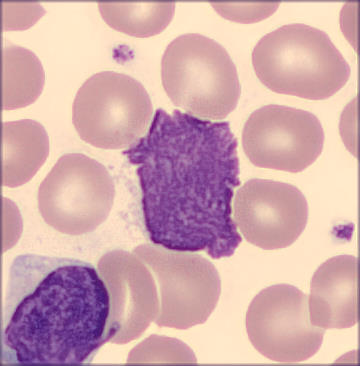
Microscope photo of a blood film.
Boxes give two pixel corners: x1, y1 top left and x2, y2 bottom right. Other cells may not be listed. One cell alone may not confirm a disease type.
x1=0 y1=231 x2=121 y2=366: neutrophil
x1=124 y1=106 x2=240 y2=258: lysed cell